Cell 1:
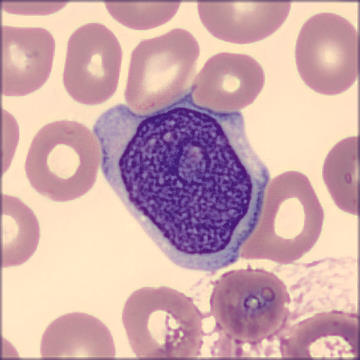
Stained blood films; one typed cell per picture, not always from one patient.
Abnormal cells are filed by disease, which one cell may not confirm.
Undifferentiated blast.
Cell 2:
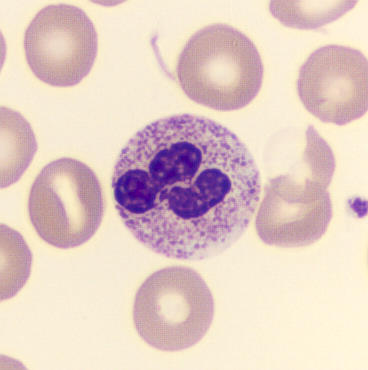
Neutrophil.
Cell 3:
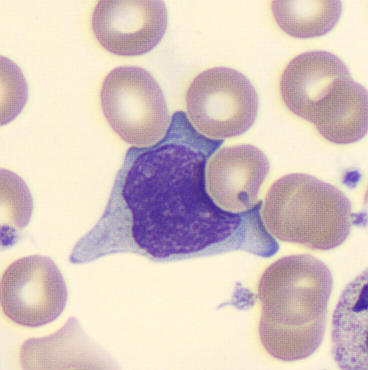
Hyperbasophilic/activated lymphocyte.